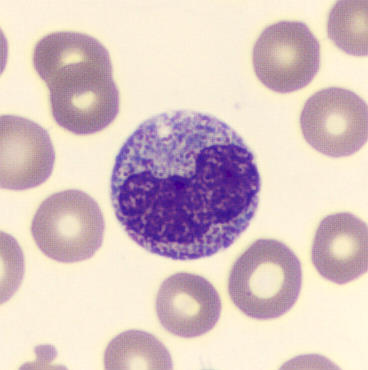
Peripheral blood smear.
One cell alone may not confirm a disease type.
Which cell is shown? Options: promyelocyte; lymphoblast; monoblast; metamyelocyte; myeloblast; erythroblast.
Metamyelocyte.